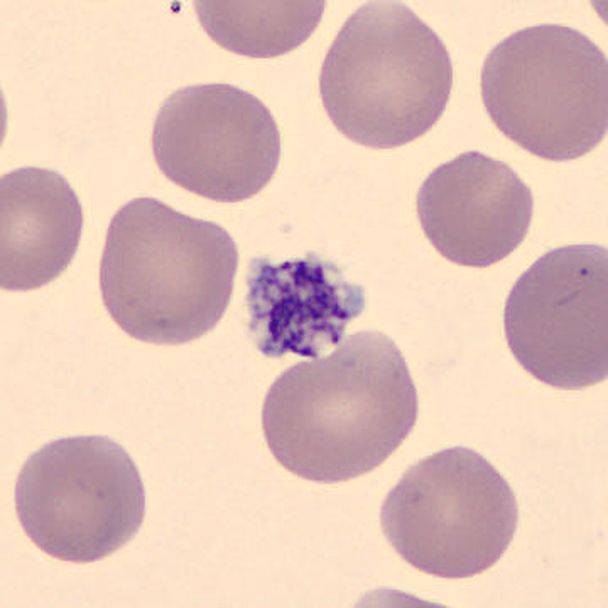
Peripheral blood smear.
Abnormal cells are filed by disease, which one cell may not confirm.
The cell is a giant platelet.